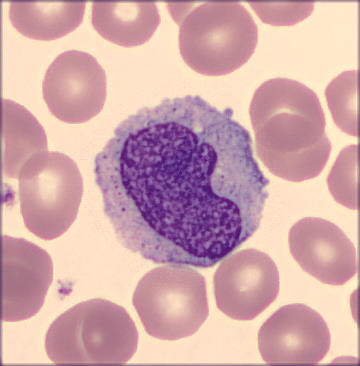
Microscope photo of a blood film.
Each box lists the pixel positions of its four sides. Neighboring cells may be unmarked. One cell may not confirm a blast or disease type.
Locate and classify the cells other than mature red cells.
Monocyte: left=92, top=93, right=270, bottom=269